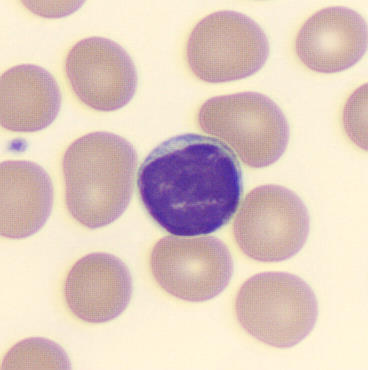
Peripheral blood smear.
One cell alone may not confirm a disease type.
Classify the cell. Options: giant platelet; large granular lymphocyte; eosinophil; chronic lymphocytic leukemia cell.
Chronic lymphocytic leukemia cell.